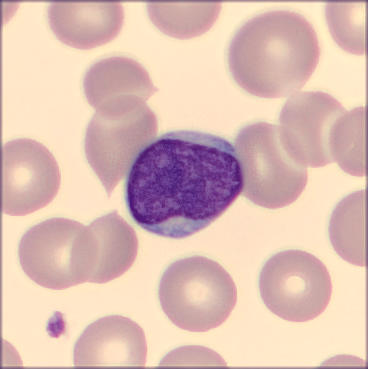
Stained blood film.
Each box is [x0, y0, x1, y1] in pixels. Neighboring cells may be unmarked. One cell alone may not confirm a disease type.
Chronic lymphocytic leukemia cell: [124, 126, 244, 239]